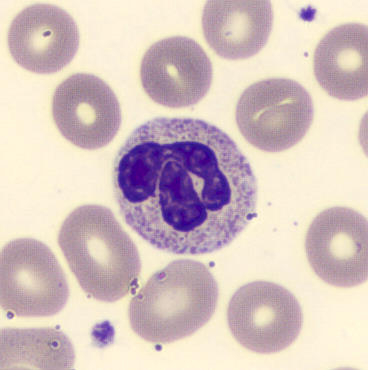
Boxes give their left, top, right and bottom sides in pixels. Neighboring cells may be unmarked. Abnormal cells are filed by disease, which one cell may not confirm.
Microscope photo of a blood film.
Neutrophil: left=112, top=113, right=260, bottom=259